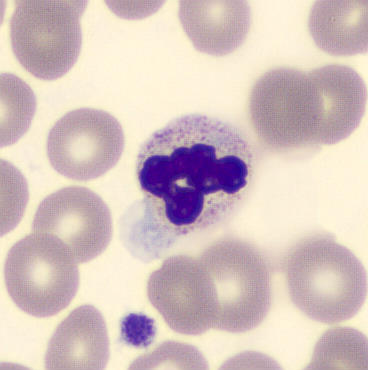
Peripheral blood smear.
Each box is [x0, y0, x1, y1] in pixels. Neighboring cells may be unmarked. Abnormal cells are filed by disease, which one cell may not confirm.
Neutrophil: [131, 109, 255, 252]